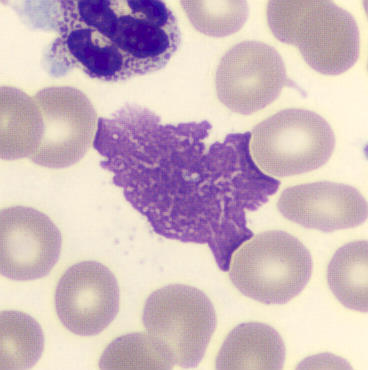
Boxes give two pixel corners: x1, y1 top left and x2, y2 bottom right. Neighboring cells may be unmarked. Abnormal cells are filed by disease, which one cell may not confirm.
Stained blood film.
Lysed cell: x1=90 y1=105 x2=278 y2=273